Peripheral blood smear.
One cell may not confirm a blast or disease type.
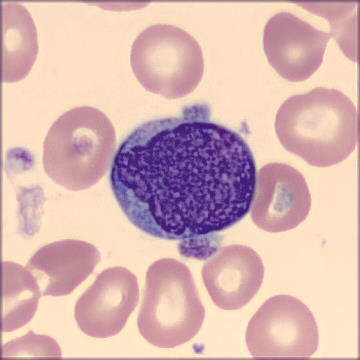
Cell type: undifferentiated blast.